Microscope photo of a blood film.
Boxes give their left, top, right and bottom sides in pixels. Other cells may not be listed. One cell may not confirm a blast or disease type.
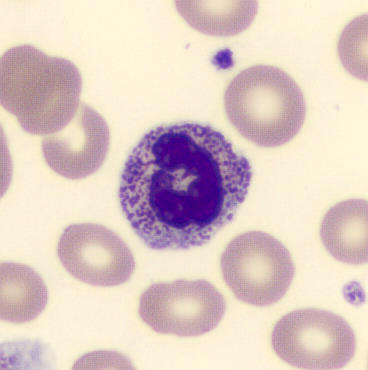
left=115, top=118, right=254, bottom=253: neutrophil